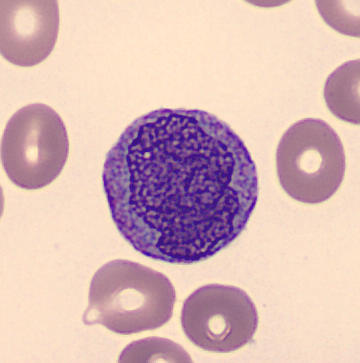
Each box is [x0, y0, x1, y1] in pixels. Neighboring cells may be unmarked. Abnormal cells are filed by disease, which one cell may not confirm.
Stained blood film.
Monoblast: [100, 105, 259, 264]